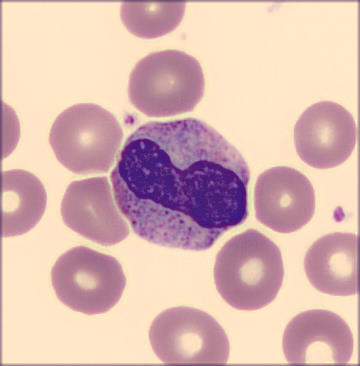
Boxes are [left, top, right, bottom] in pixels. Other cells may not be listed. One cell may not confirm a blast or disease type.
Stained blood film.
Metamyelocyte: [110, 116, 251, 253]